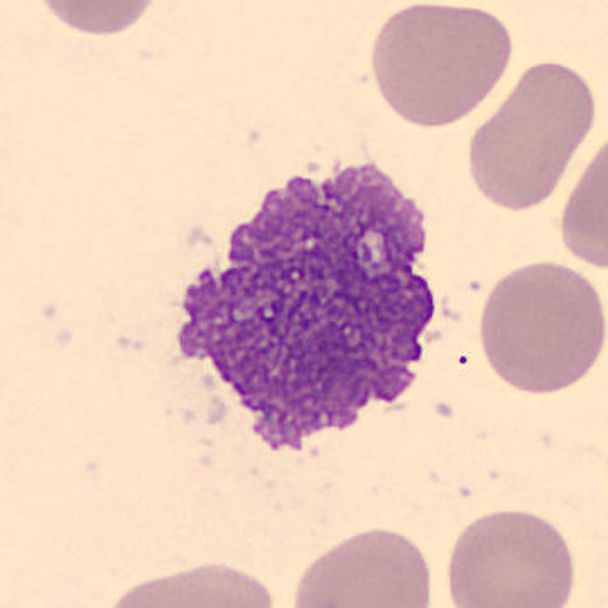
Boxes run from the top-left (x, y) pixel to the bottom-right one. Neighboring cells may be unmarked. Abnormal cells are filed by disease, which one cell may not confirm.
Peripheral blood smear.
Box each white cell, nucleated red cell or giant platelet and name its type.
Lysed cell: (180, 166) to (434, 451)